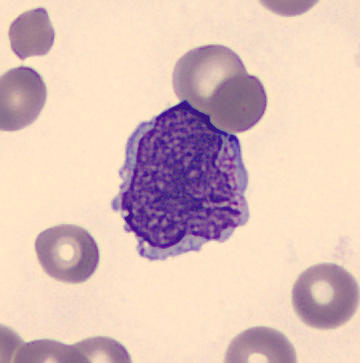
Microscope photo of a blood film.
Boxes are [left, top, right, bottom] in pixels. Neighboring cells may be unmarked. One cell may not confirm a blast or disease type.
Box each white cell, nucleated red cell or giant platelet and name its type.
Lymphoblast: [111, 101, 252, 261]